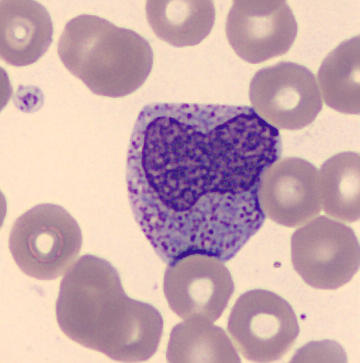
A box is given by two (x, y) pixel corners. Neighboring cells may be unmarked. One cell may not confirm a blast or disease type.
Stained blood film.
(122, 100)-(281, 266): myelocyte